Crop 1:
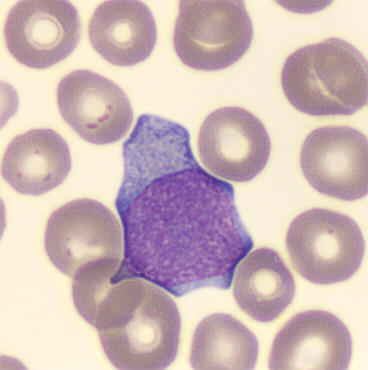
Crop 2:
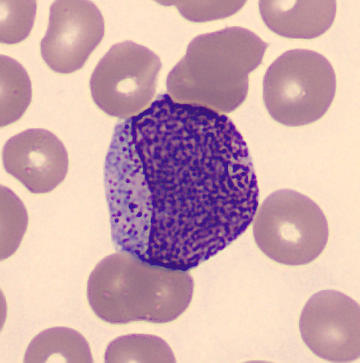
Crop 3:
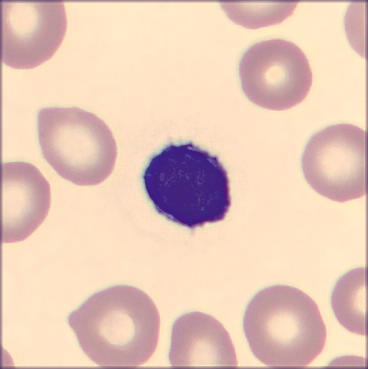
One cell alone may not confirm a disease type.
Stained blood films; one typed cell per picture, not always from one patient.
Crop 1: undifferentiated blast
Crop 2: promyelocyte
Crop 3: chronic lymphocytic leukemia cell